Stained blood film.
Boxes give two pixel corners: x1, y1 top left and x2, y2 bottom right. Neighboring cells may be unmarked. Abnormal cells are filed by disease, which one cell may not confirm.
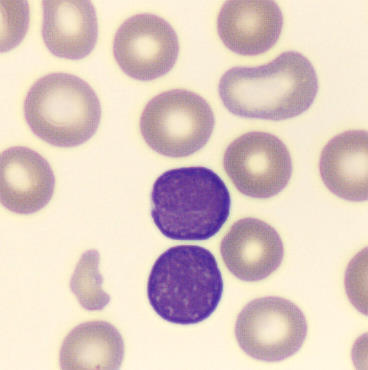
Follicular lymphoma cell: x1=144 y1=243 x2=225 y2=327
Follicular lymphoma cell: x1=146 y1=163 x2=233 y2=242